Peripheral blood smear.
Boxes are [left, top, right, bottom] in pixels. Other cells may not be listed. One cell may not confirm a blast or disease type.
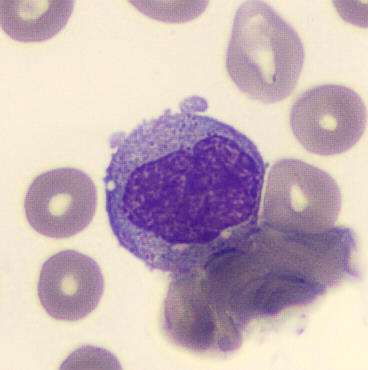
Monocyte: [100, 101, 266, 276]